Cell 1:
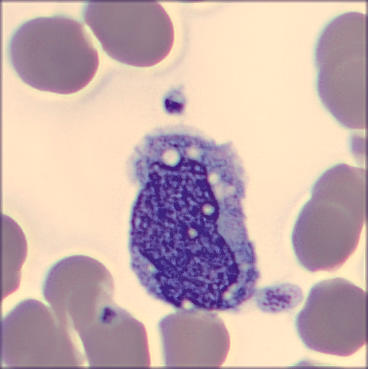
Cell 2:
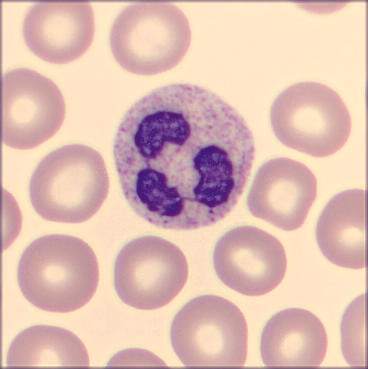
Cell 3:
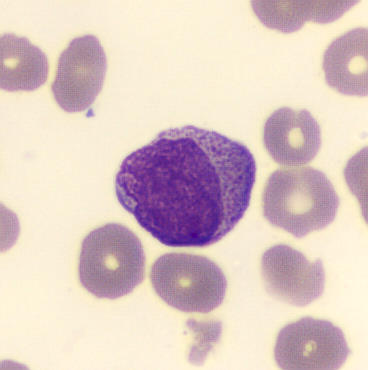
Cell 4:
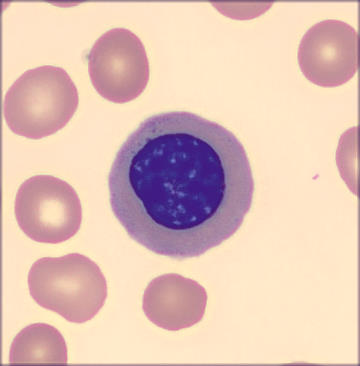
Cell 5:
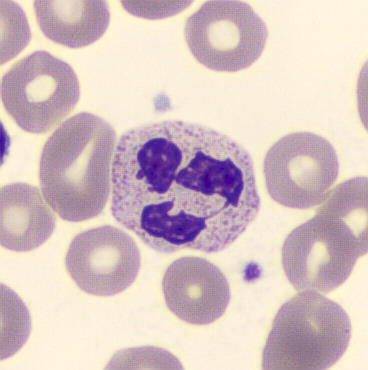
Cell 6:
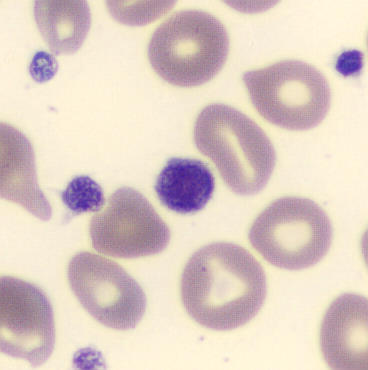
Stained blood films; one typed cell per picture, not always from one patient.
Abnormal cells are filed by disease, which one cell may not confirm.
Cell 1: monocyte
Cell 2: neutrophil
Cell 3: acute promyelocytic leukemia (AML-M3) cell
Cell 4: erythroblast
Cell 5: neutrophil
Cell 6: giant platelet